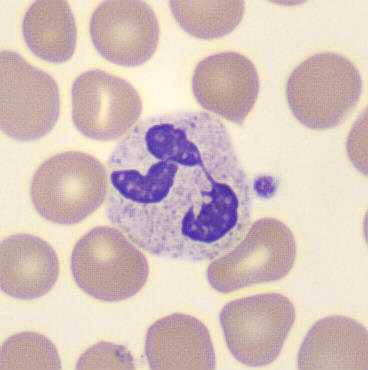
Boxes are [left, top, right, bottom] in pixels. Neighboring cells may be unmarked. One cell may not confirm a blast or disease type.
Peripheral blood smear.
Neutrophil: [102, 106, 253, 264]